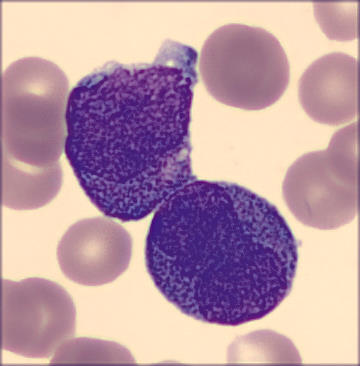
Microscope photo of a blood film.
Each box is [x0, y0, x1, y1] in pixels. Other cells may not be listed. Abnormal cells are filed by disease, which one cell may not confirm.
Acute promyelocytic leukemia (AML-M3) cell: [61, 49, 197, 221]
Acute promyelocytic leukemia (AML-M3) cell: [143, 177, 299, 330]